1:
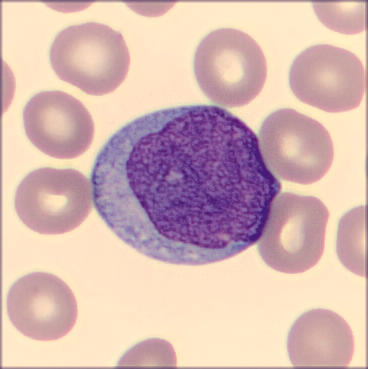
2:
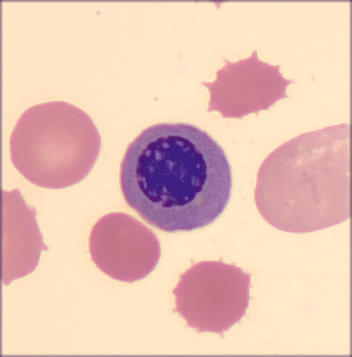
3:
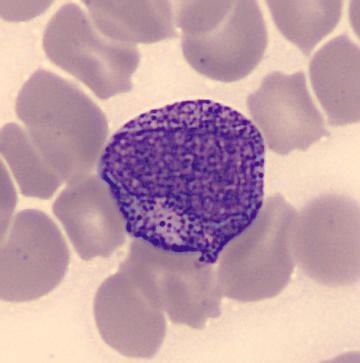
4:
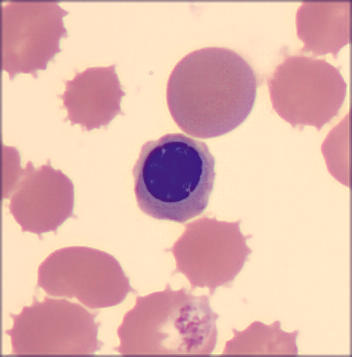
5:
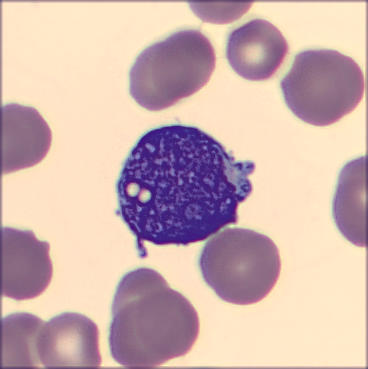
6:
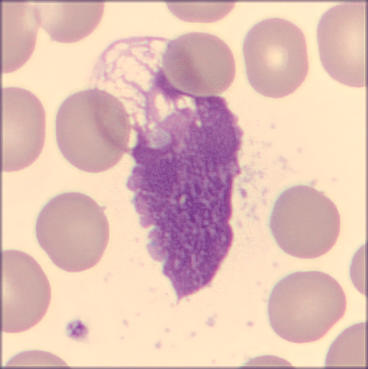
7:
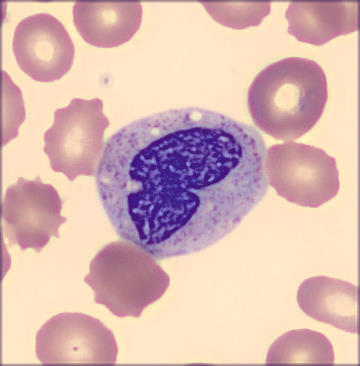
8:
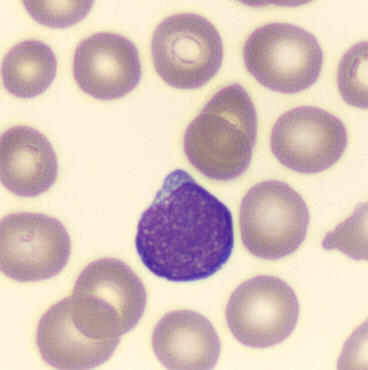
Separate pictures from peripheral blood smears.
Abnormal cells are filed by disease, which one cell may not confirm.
1: monoblast
2: erythroblast
3: promyelocyte
4: erythroblast
5: lymphoblast
6: lysed cell
7: metamyelocyte
8: lymphoblast